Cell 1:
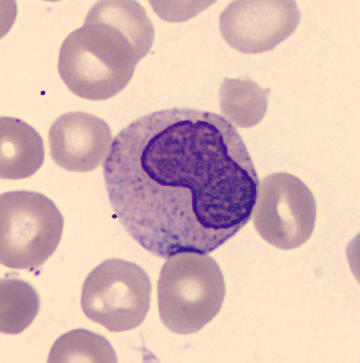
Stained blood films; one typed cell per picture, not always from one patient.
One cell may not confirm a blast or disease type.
Metamyelocyte.
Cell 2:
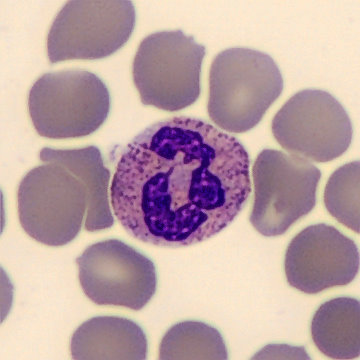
Neutrophil.
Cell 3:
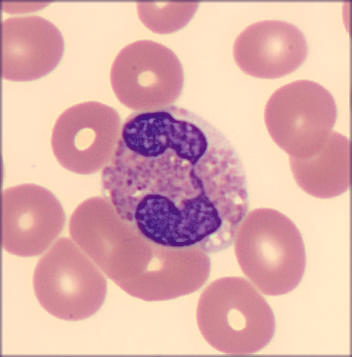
Eosinophil.